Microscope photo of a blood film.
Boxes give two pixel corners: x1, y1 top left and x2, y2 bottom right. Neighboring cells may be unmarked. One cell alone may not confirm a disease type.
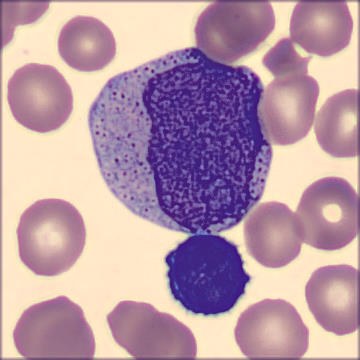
Acute promyelocytic leukemia (AML-M3) cell: x1=87 y1=46 x2=274 y2=235